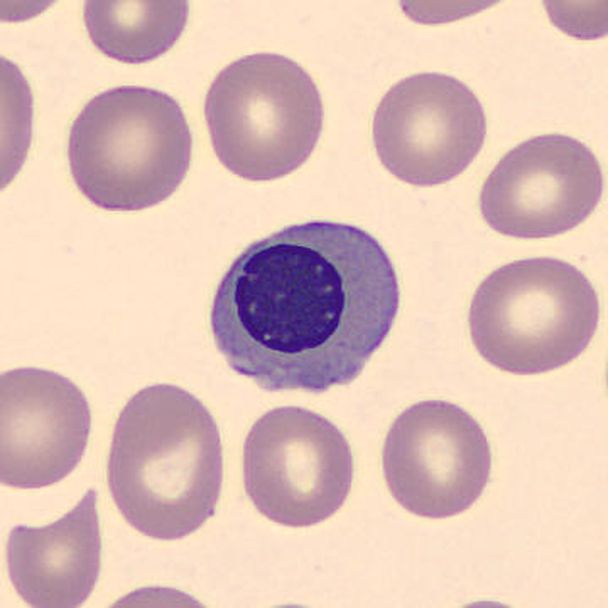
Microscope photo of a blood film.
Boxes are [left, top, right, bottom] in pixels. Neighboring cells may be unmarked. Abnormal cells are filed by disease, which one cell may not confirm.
Erythroblast: [211, 219, 400, 395]